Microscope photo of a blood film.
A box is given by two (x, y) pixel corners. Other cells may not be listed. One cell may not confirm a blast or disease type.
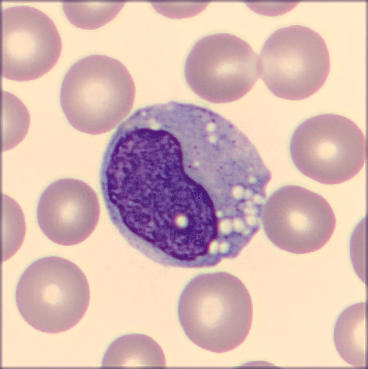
Monocyte: (97, 100)-(269, 272)